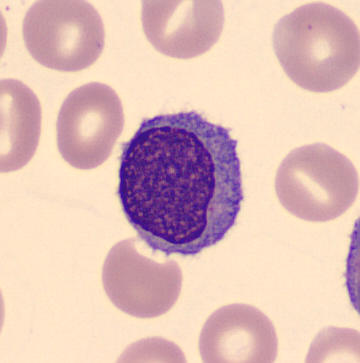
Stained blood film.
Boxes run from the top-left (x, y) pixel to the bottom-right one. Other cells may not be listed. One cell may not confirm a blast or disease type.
(114, 109) to (244, 257): marginal zone lymphoma cell